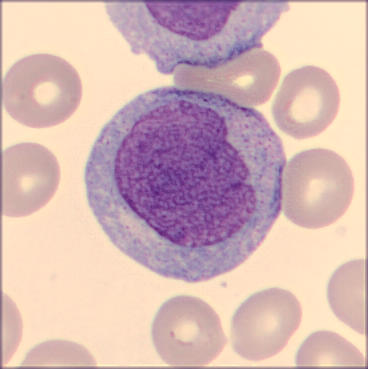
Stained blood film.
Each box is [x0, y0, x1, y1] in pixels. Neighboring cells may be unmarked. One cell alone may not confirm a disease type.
[83, 83, 288, 285]: monoblast
[106, 0, 288, 75]: monoblast